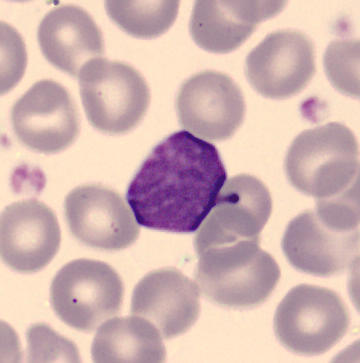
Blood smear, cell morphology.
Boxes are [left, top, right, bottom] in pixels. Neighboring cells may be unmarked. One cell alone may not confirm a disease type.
Follicular lymphoma cell: [125, 130, 226, 234]